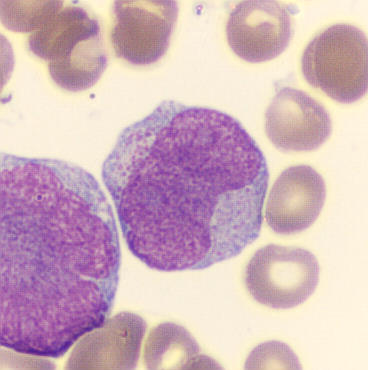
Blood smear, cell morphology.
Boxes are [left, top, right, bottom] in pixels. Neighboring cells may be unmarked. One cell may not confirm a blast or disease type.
Lysed cell: [0, 111, 113, 349]
Acute promyelocytic leukemia (AML-M3) cell: [99, 98, 274, 277]